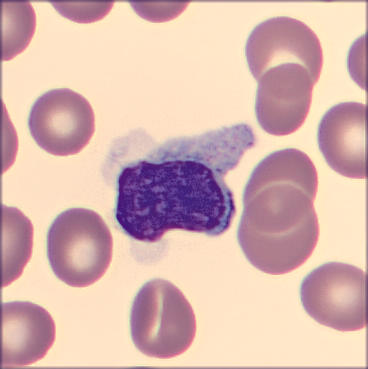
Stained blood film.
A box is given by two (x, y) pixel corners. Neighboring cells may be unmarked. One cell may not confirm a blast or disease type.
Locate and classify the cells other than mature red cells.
Lymphocyte: (112, 122)-(242, 263)